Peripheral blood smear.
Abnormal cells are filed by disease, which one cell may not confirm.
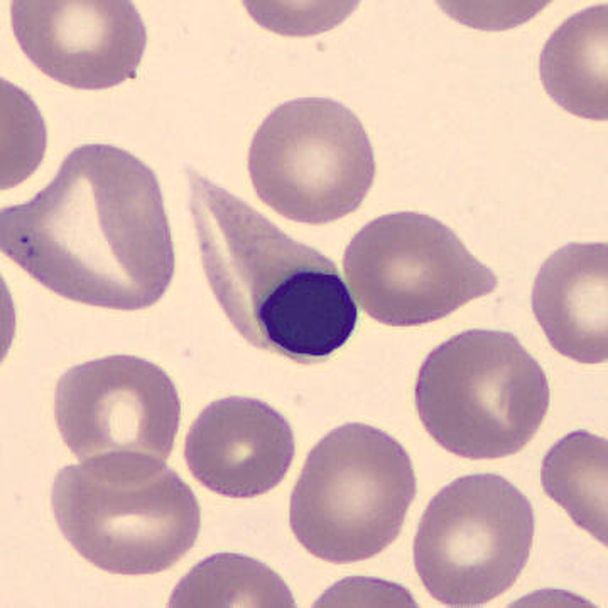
This is an erythroblast.